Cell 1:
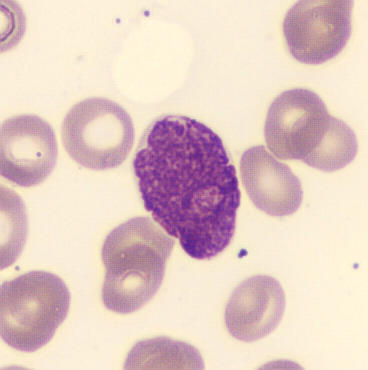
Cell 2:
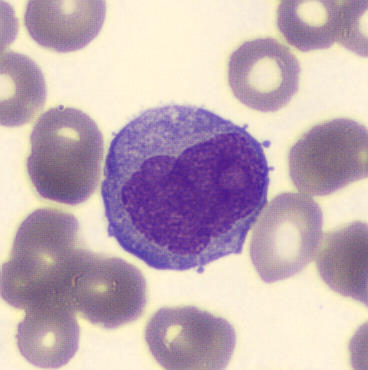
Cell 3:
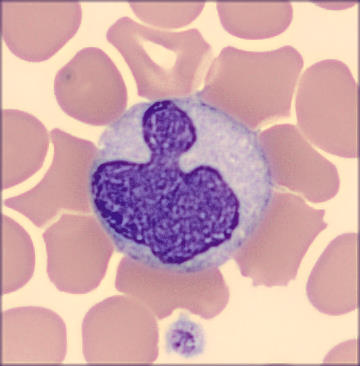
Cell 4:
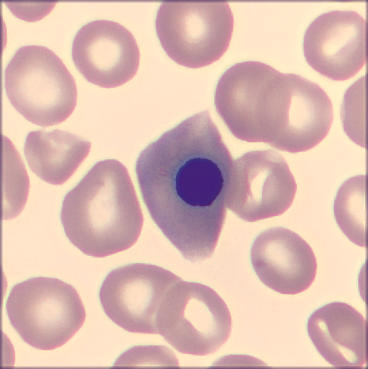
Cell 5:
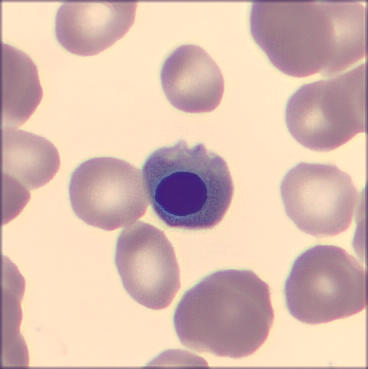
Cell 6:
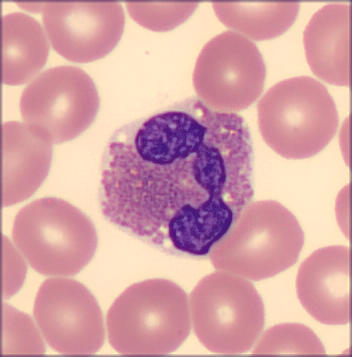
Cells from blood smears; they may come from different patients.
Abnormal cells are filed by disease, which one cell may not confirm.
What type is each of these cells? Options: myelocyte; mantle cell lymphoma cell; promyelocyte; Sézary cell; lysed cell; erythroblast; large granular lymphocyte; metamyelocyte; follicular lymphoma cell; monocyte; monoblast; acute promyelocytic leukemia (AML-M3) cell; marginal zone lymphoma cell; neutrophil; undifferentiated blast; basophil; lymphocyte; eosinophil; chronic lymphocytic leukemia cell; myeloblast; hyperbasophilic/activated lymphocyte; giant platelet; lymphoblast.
Cell 1: lymphoblast
Cell 2: monoblast
Cell 3: monocyte
Cell 4: erythroblast
Cell 5: erythroblast
Cell 6: eosinophil